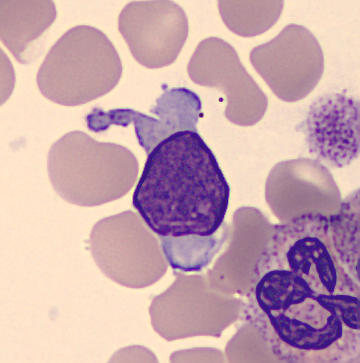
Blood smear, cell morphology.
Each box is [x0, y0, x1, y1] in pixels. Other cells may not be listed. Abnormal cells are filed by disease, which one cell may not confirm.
Large granular lymphocyte: [132, 127, 230, 268]